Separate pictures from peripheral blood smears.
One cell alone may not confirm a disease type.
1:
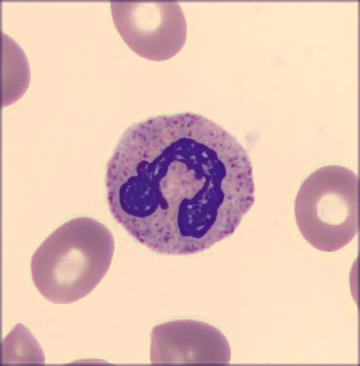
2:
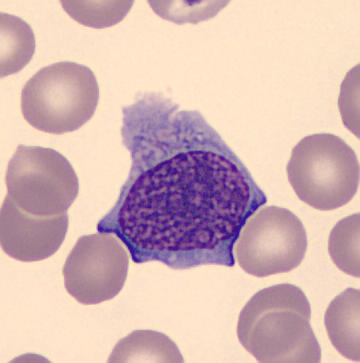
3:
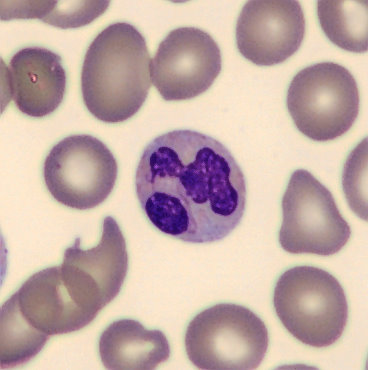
1: neutrophil
2: hyperbasophilic/activated lymphocyte
3: neutrophil